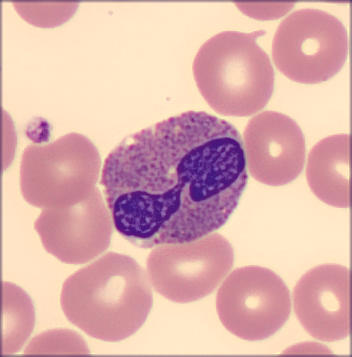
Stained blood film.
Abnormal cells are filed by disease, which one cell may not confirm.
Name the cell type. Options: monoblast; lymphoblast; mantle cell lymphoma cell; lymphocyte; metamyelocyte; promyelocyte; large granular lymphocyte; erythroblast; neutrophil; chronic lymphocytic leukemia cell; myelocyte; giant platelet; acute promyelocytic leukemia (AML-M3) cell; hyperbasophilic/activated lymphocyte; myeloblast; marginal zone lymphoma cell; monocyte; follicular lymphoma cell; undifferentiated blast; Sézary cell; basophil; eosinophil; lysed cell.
Eosinophil.